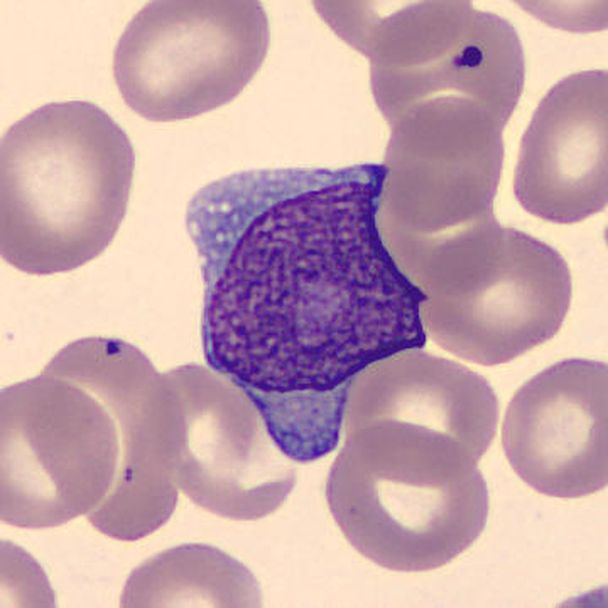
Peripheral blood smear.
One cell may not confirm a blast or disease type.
Myeloblast.